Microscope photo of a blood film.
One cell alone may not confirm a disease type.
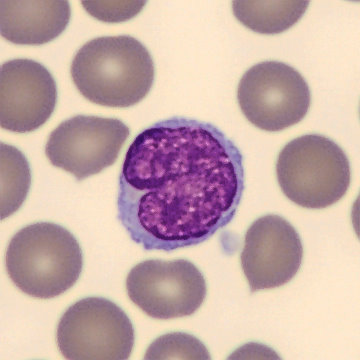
Follicular lymphoma cell.